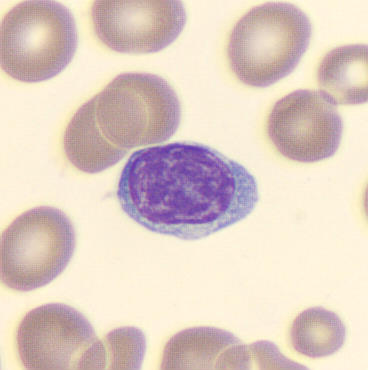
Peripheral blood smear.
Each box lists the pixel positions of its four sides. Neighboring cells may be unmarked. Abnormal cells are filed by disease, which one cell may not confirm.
Chronic lymphocytic leukemia cell: left=113, top=135, right=262, bottom=243